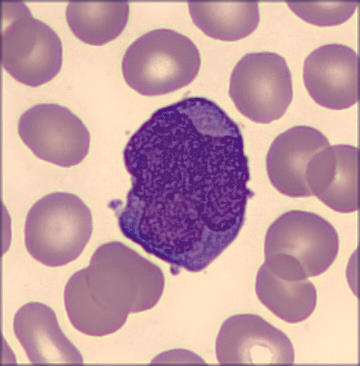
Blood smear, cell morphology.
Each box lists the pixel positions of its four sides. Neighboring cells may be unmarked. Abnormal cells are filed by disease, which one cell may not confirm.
Acute promyelocytic leukemia (AML-M3) cell: left=117, top=97, right=253, bottom=272